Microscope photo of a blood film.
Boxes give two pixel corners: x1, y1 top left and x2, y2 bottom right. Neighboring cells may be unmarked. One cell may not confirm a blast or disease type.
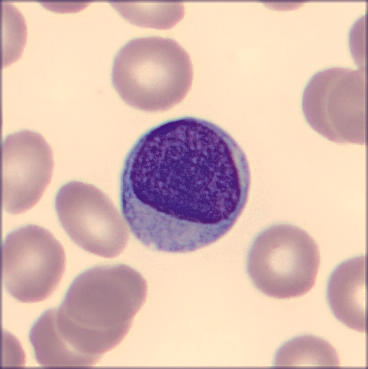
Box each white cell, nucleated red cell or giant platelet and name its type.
Lymphocyte: x1=116 y1=116 x2=251 y2=256